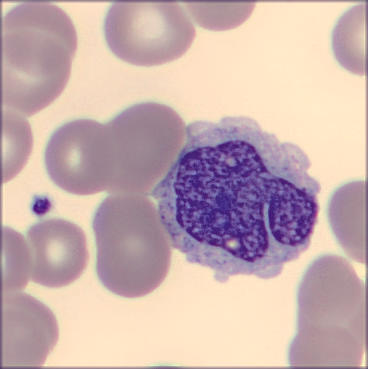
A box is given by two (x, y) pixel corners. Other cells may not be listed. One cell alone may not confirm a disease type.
Microscope photo of a blood film.
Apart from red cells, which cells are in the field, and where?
Monocyte: (151, 115)-(320, 281)